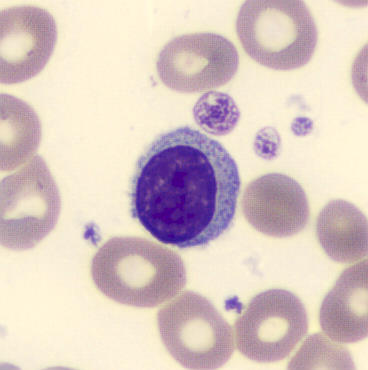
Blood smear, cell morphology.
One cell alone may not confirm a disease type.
This is a lymphocyte.